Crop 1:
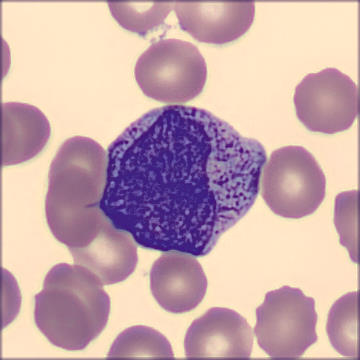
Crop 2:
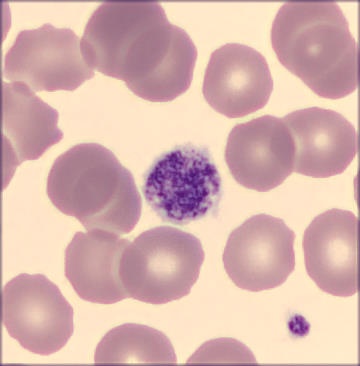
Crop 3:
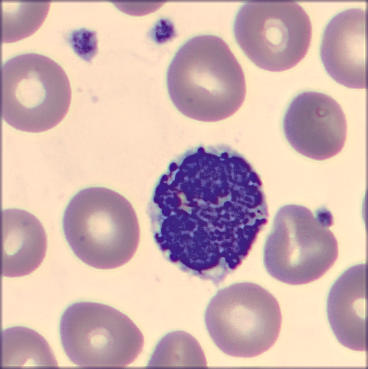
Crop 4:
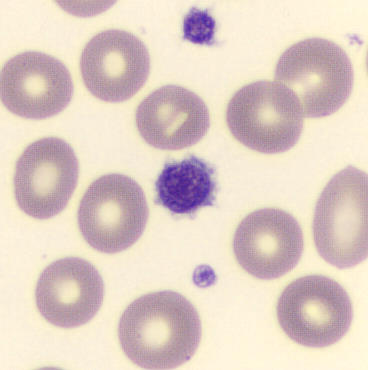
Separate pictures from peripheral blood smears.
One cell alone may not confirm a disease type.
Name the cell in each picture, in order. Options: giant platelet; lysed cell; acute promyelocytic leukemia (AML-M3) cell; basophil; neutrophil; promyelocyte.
Crop 1: acute promyelocytic leukemia (AML-M3) cell
Crop 2: giant platelet
Crop 3: basophil
Crop 4: giant platelet